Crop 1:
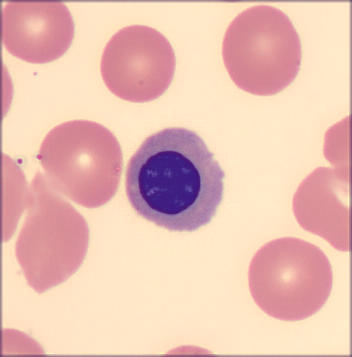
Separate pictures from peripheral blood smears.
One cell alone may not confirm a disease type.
Erythroblast.
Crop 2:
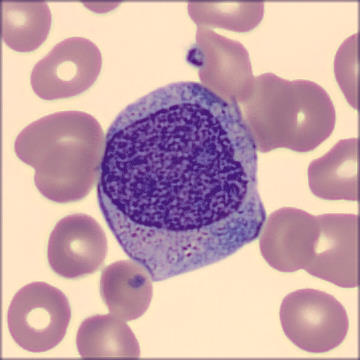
Acute promyelocytic leukemia (AML-M3) cell.
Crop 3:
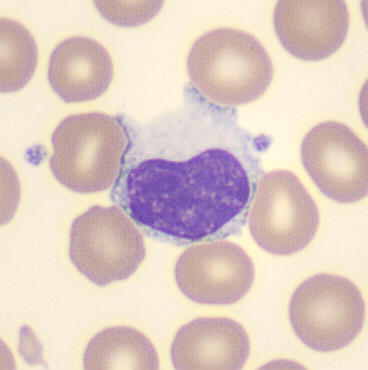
Chronic lymphocytic leukemia cell.